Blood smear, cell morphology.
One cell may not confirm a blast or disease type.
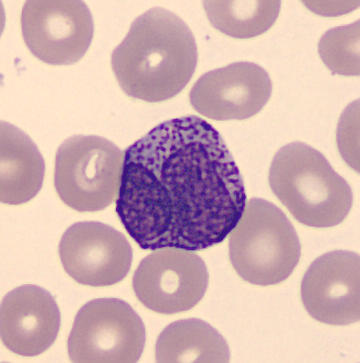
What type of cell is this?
This is a myelocyte.